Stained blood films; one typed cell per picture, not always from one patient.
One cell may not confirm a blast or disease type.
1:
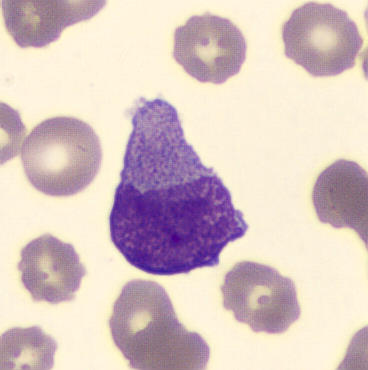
Acute promyelocytic leukemia (AML-M3) cell.
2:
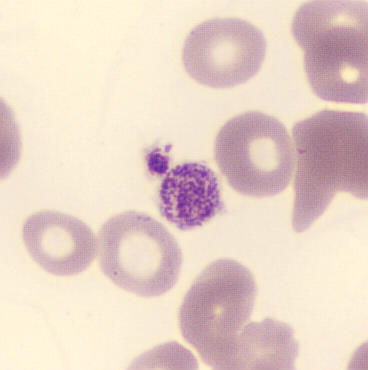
Giant platelet.
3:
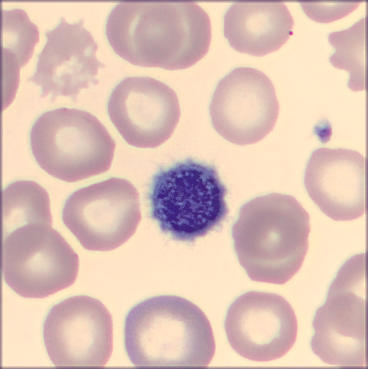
Giant platelet.
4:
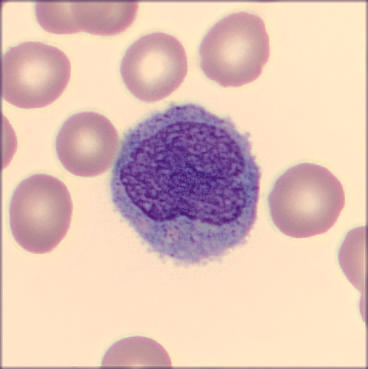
Monocyte.